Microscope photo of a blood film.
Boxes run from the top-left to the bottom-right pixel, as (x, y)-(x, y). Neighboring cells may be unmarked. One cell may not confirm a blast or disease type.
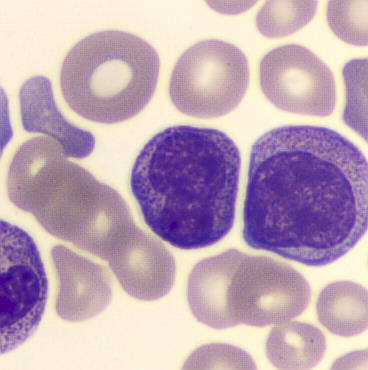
(129, 122)-(243, 250): metamyelocyte